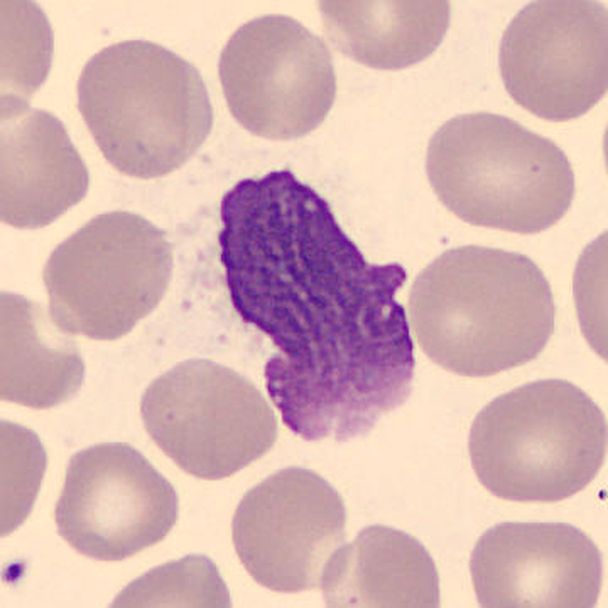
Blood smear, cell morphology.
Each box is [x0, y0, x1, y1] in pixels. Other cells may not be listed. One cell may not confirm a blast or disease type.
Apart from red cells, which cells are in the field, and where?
Lysed cell: [218, 165, 417, 444]